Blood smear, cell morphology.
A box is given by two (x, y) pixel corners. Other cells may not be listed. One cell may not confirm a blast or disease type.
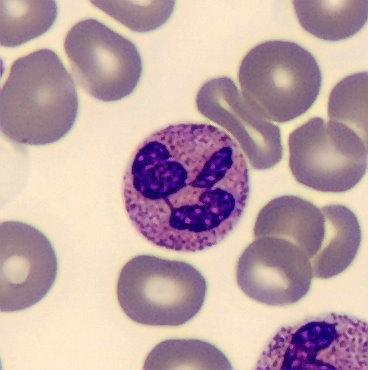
Neutrophil: (120, 119)-(253, 255)